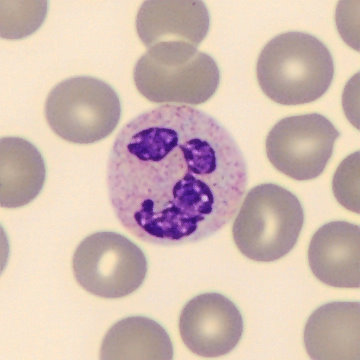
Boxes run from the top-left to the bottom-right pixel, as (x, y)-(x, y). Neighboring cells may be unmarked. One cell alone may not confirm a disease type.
Peripheral blood smear.
(102, 101)-(248, 247): neutrophil